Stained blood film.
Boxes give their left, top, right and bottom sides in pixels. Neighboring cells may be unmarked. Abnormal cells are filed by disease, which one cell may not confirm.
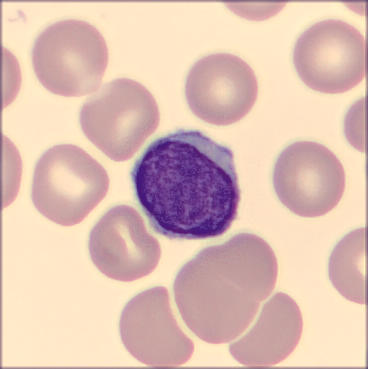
Chronic lymphocytic leukemia cell: left=130, top=126, right=241, bottom=241